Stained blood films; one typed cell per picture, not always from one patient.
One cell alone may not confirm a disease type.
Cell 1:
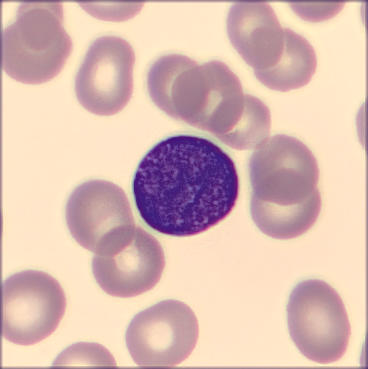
Lymphoblast.
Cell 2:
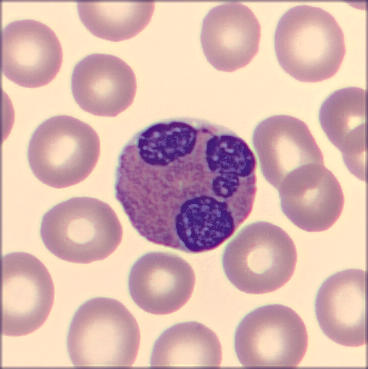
Eosinophil.
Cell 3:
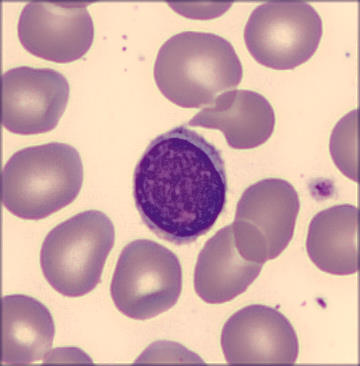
Follicular lymphoma cell.
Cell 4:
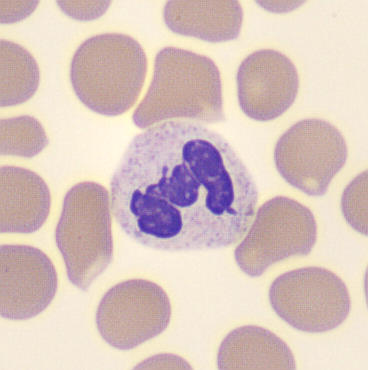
Neutrophil.